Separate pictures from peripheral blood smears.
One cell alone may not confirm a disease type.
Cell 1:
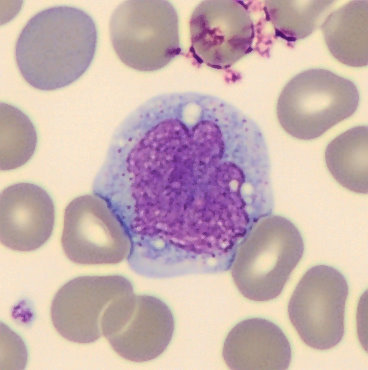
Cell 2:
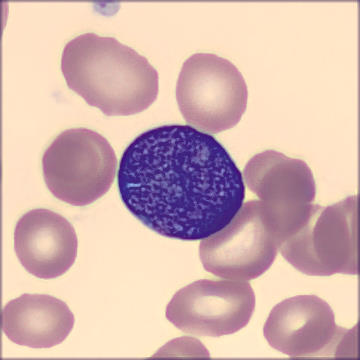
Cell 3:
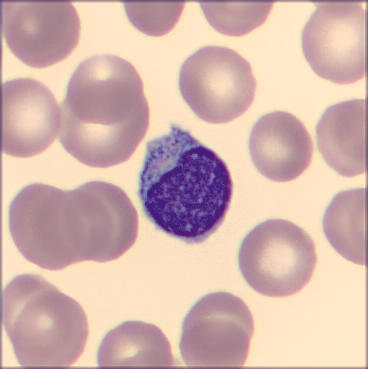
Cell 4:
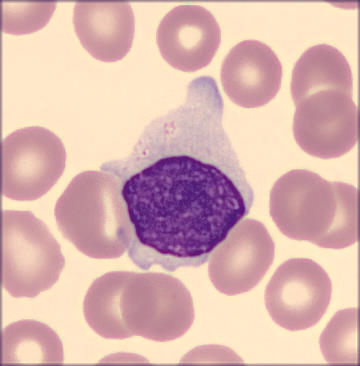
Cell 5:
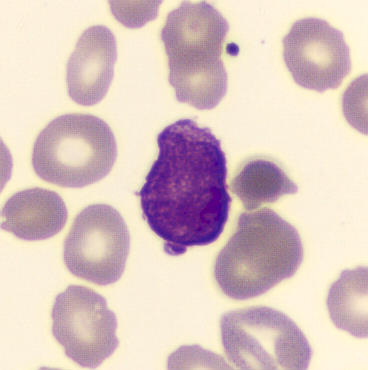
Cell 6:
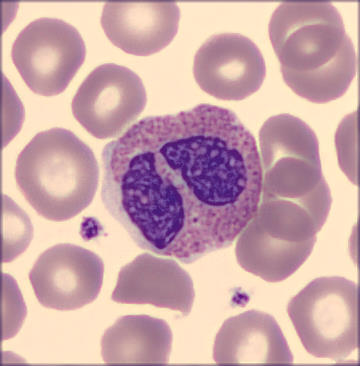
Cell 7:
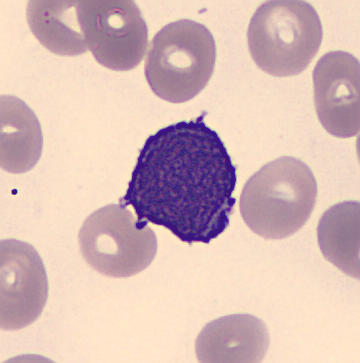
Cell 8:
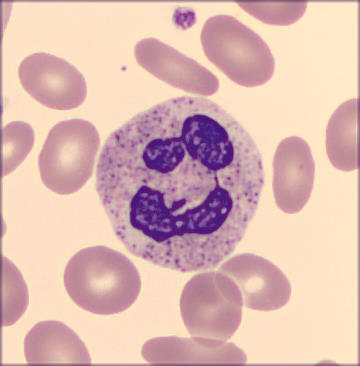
Cell 1: monocyte
Cell 2: undifferentiated blast
Cell 3: lymphocyte
Cell 4: large granular lymphocyte
Cell 5: acute promyelocytic leukemia (AML-M3) cell
Cell 6: eosinophil
Cell 7: acute promyelocytic leukemia (AML-M3) cell
Cell 8: neutrophil